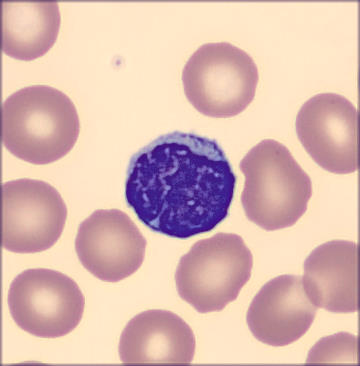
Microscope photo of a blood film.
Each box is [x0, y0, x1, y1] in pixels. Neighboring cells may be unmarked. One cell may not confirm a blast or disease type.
[123, 129, 236, 239]: follicular lymphoma cell